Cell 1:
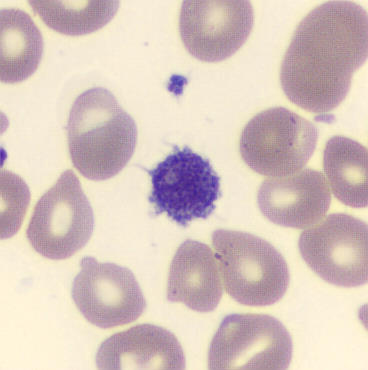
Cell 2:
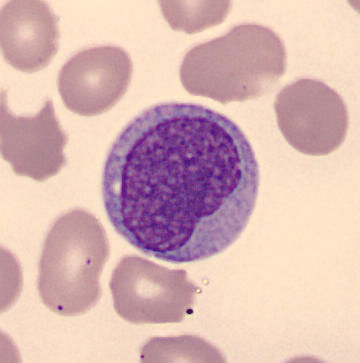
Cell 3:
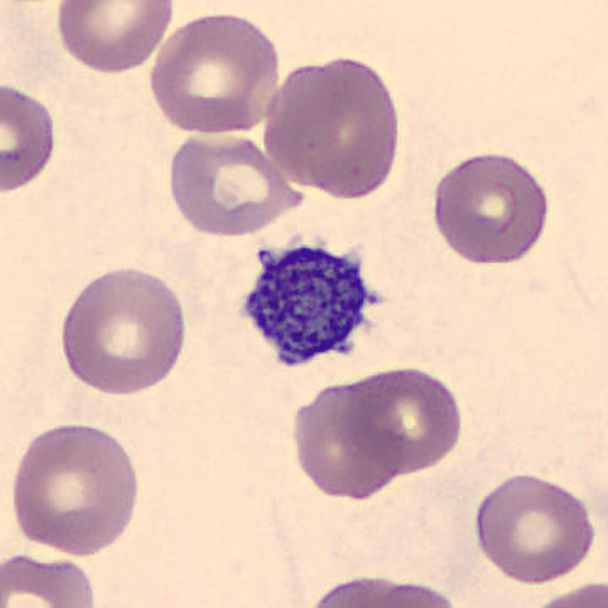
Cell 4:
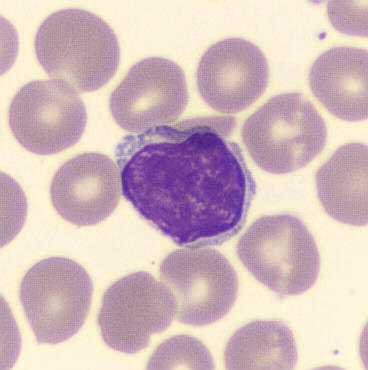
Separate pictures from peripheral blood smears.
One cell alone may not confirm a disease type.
Cell 1: giant platelet
Cell 2: monoblast
Cell 3: giant platelet
Cell 4: chronic lymphocytic leukemia cell